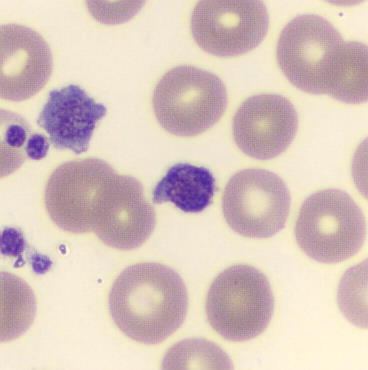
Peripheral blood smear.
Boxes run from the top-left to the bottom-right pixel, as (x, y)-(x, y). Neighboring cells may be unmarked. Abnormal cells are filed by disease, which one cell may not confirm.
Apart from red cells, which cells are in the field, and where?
Giant platelet: (37, 84)-(106, 153)
Giant platelet: (153, 161)-(218, 212)